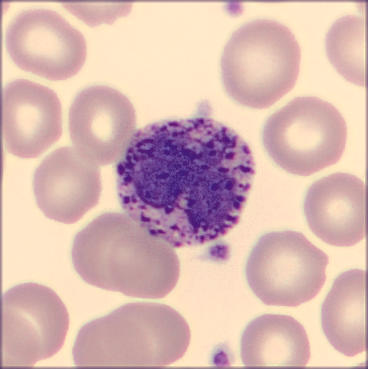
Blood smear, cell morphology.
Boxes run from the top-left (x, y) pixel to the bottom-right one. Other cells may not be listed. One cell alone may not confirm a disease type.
Basophil: (114, 114) to (255, 248)